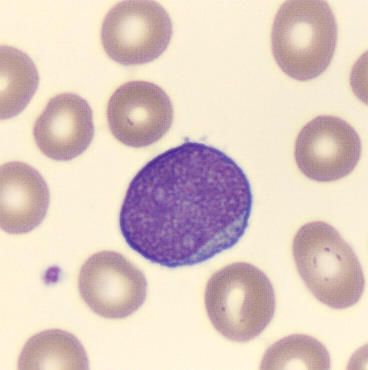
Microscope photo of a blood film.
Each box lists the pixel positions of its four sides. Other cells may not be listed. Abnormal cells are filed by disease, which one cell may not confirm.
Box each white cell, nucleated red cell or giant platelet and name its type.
Undifferentiated blast: left=116, top=137, right=257, bottom=270